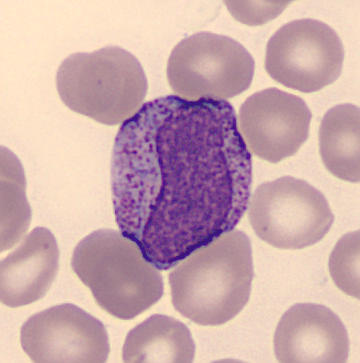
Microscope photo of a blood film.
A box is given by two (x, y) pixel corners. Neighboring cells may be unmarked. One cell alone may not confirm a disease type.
(105, 91)-(252, 272): promyelocyte